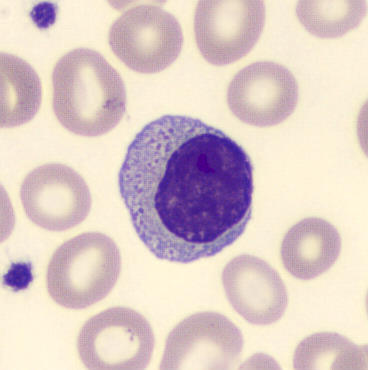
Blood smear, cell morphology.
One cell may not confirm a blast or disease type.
This is a large granular lymphocyte.